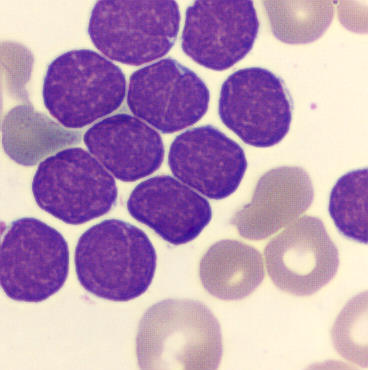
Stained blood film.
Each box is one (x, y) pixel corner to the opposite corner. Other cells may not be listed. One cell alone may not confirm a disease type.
5 cells are marked: follicular lymphoma cell (5).
Follicular lymphoma cell: (9, 126) to (120, 211)
Follicular lymphoma cell: (33, 39) to (120, 116)
Follicular lymphoma cell: (72, 194) to (157, 296)
Follicular lymphoma cell: (118, 51) to (200, 126)
Follicular lymphoma cell: (210, 66) to (297, 156)